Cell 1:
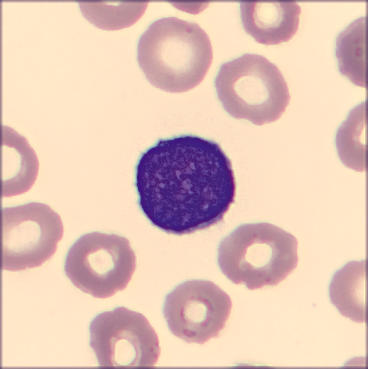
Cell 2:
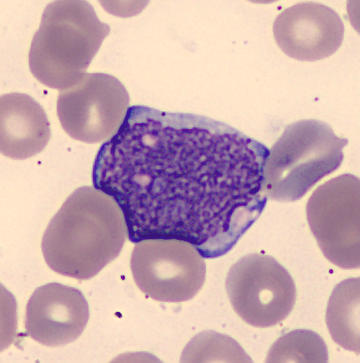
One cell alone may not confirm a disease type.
Stained blood films; one typed cell per picture, not always from one patient.
Cell 1: lymphoblast
Cell 2: myeloblast